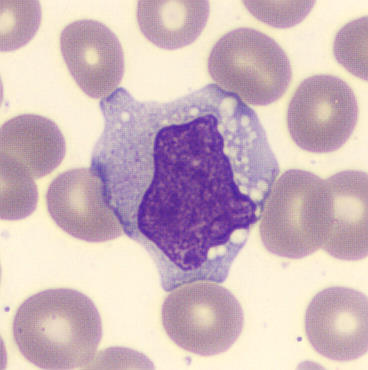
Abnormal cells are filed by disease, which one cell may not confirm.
Peripheral blood smear.
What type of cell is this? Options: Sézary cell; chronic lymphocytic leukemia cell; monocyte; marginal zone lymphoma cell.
Monocyte.